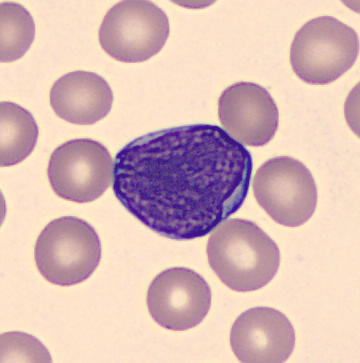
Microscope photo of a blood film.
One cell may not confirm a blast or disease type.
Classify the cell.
This is a lymphoblast.